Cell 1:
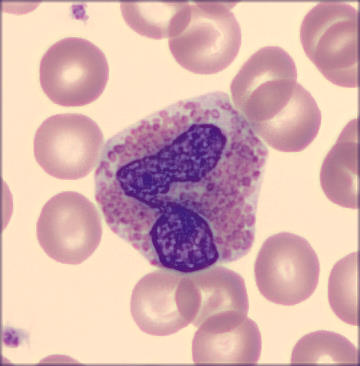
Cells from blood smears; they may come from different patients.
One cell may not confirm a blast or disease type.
Eosinophil.
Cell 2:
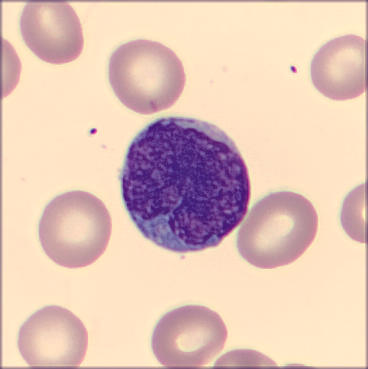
Lymphoblast.
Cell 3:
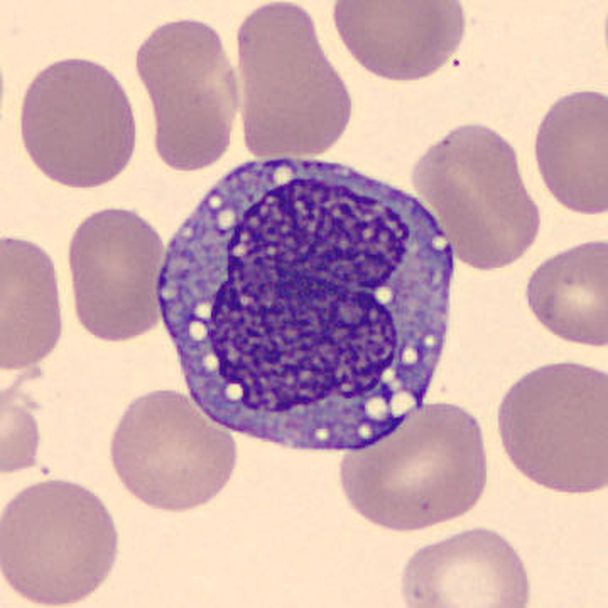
Monoblast.
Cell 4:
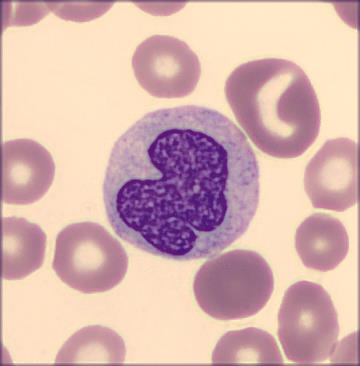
Monocyte.
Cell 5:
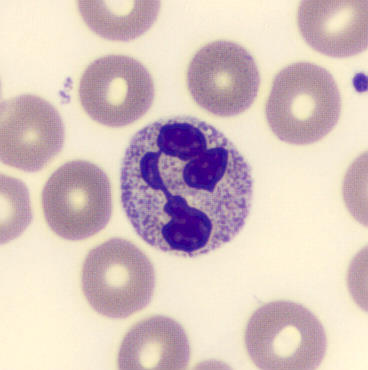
Neutrophil.
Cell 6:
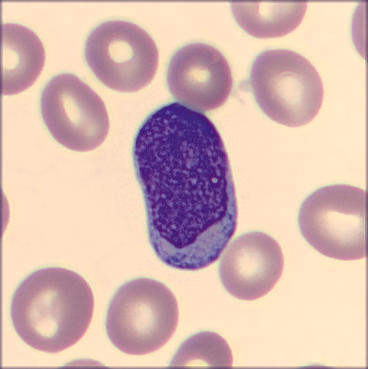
Undifferentiated blast.